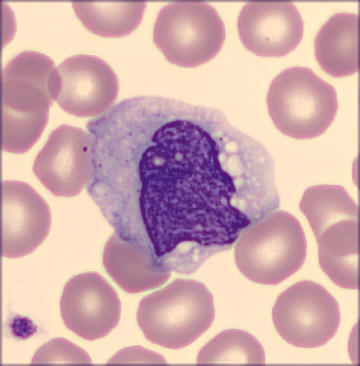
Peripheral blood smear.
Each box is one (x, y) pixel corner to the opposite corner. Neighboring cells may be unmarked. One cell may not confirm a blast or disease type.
Monocyte: (81, 93) to (275, 276)